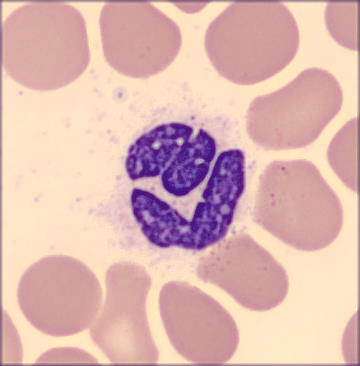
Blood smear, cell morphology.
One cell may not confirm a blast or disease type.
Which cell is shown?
The cell is a neutrophil.